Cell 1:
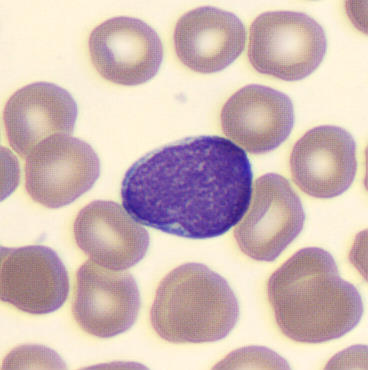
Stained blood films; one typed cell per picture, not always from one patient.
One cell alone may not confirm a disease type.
Undifferentiated blast.
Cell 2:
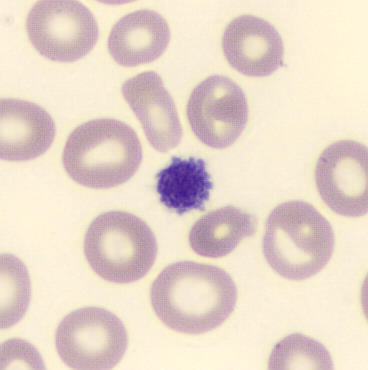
Giant platelet.
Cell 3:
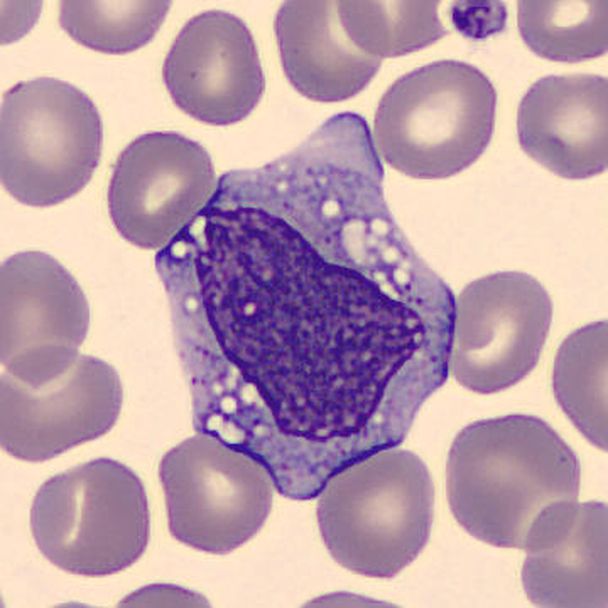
Hyperbasophilic/activated lymphocyte.
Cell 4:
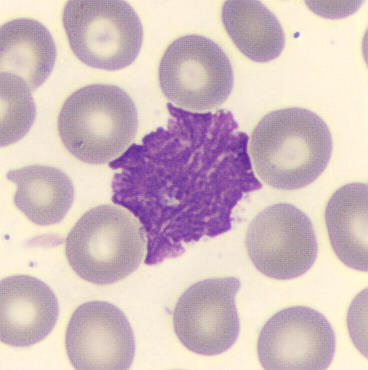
Lysed cell.